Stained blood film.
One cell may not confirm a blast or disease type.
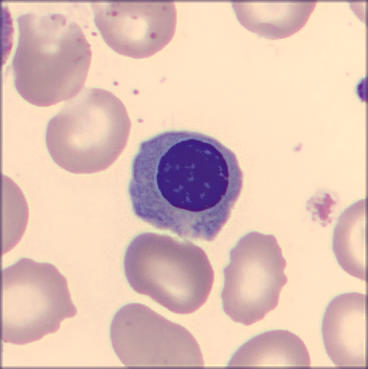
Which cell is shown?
The cell is an erythroblast.